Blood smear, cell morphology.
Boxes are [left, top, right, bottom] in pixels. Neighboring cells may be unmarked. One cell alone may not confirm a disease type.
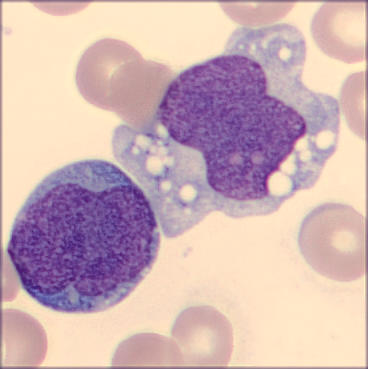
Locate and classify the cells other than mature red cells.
Monoblast: [4, 157, 162, 314]
Monoblast: [154, 27, 337, 219]